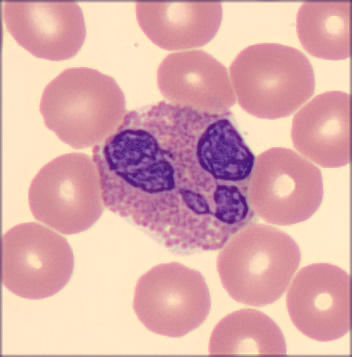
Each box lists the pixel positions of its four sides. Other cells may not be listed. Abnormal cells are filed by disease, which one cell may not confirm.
Stained blood film.
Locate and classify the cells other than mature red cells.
Eosinophil: left=93, top=96, right=256, bottom=256